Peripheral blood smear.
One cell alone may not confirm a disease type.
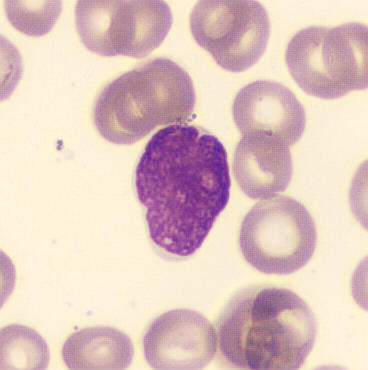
Lymphoblast.